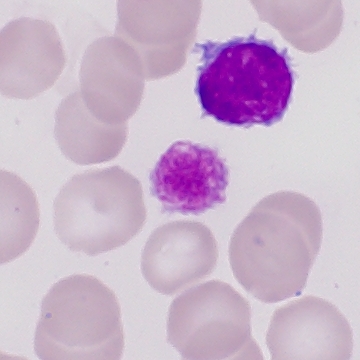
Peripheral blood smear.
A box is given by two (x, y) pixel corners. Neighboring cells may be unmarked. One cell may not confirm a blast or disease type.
(147, 139)-(232, 215): giant platelet
(171, 29)-(315, 121): lymphocyte